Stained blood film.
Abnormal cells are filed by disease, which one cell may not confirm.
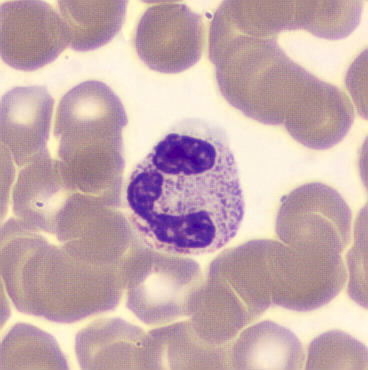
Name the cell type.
The cell is a neutrophil.